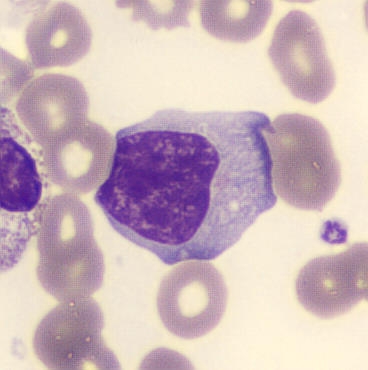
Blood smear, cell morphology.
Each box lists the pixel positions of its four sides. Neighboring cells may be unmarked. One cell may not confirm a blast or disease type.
left=93, top=105, right=279, bottom=266: hyperbasophilic/activated lymphocyte